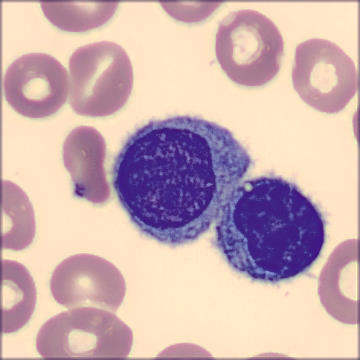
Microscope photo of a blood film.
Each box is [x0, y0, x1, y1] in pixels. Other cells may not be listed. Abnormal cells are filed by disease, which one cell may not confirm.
Lymphocyte: [214, 171, 326, 286]